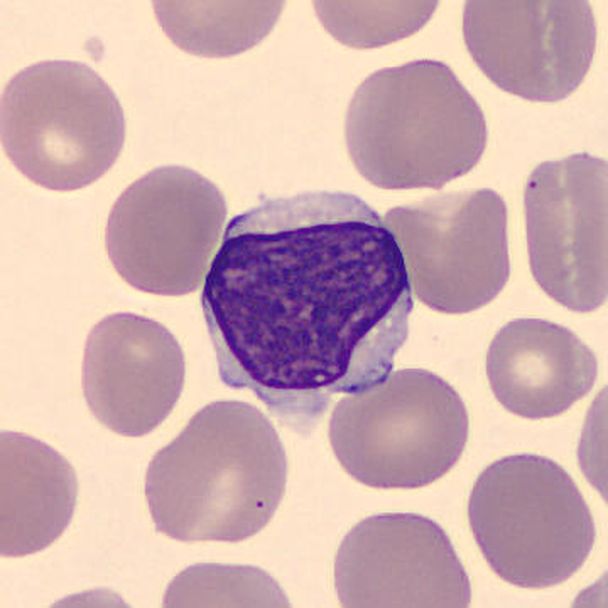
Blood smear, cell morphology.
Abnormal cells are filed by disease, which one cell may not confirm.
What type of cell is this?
This is a marginal zone lymphoma cell.